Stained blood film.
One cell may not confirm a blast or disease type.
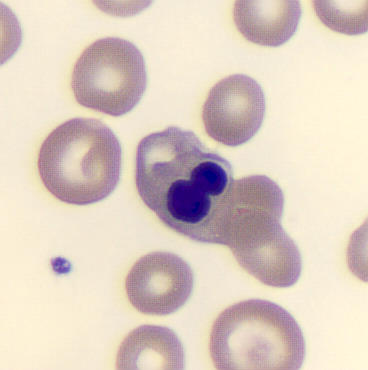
Erythroblast.